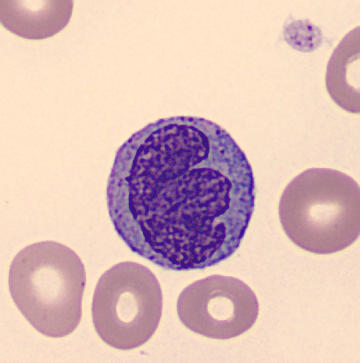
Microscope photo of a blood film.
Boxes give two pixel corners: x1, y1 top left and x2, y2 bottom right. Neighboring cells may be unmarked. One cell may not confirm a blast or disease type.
Monoblast: x1=104 y1=114 x2=257 y2=272